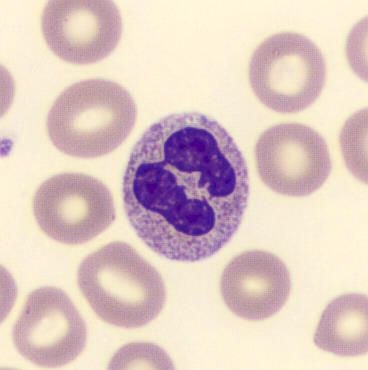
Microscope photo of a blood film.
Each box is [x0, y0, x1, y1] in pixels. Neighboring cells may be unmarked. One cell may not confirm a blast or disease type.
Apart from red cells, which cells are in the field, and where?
Neutrophil: [122, 109, 253, 264]